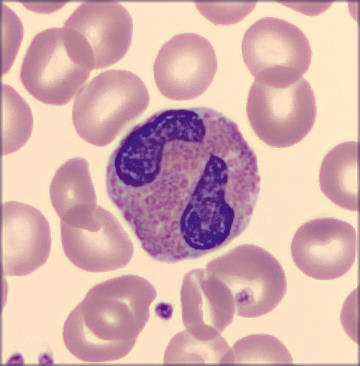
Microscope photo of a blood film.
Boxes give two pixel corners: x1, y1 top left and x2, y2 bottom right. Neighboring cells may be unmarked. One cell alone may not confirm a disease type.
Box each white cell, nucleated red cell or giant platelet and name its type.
Eosinophil: x1=104 y1=105 x2=261 y2=263